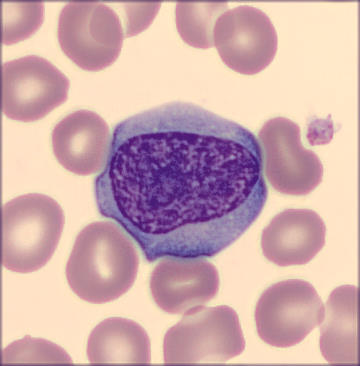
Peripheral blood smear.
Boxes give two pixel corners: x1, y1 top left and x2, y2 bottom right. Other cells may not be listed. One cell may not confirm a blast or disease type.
x1=94 y1=100 x2=269 y2=261: hyperbasophilic/activated lymphocyte